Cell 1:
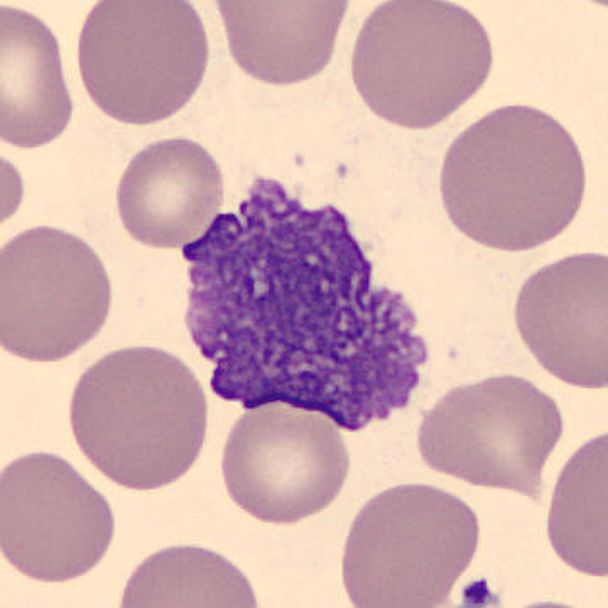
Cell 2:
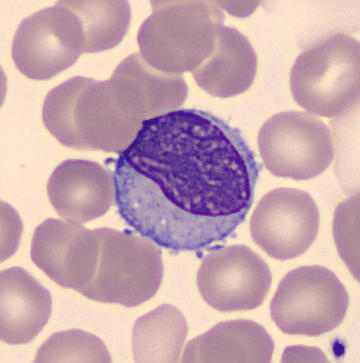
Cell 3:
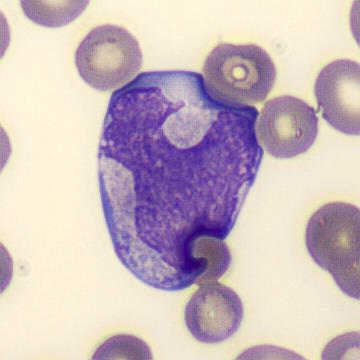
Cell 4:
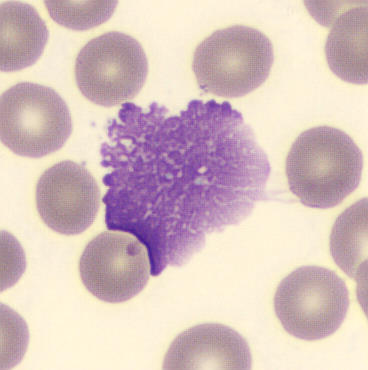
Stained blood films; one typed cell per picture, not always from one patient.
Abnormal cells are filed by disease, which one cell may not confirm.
Cell 1: lysed cell
Cell 2: hyperbasophilic/activated lymphocyte
Cell 3: acute promyelocytic leukemia (AML-M3) cell
Cell 4: lysed cell